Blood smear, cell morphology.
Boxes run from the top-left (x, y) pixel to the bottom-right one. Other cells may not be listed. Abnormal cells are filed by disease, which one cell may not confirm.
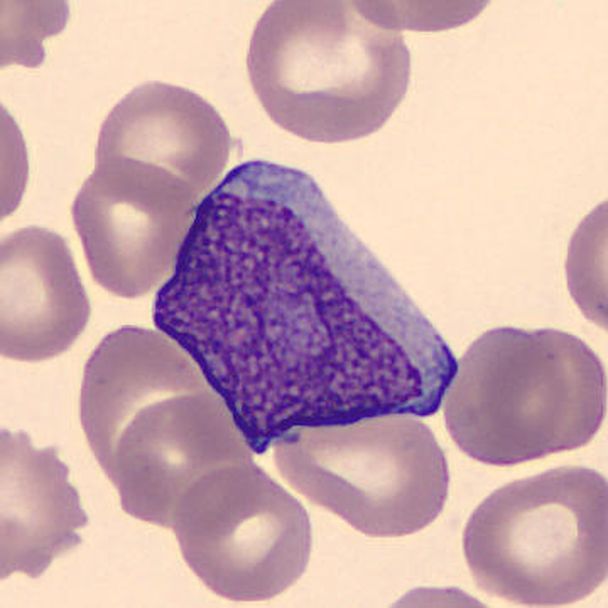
(148, 160) to (455, 456): myeloblast